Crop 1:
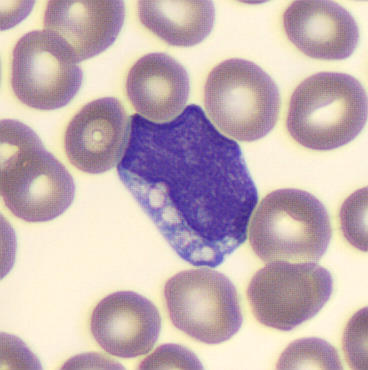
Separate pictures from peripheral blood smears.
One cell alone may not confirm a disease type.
Myeloblast.
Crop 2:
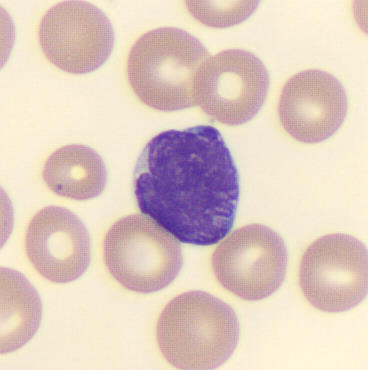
Lymphoblast.
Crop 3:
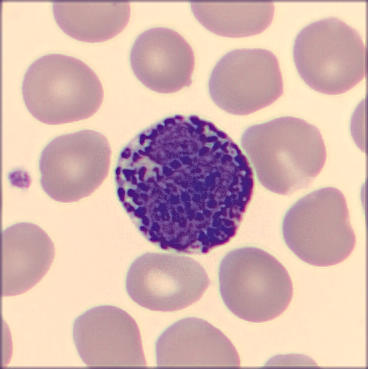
Basophil.
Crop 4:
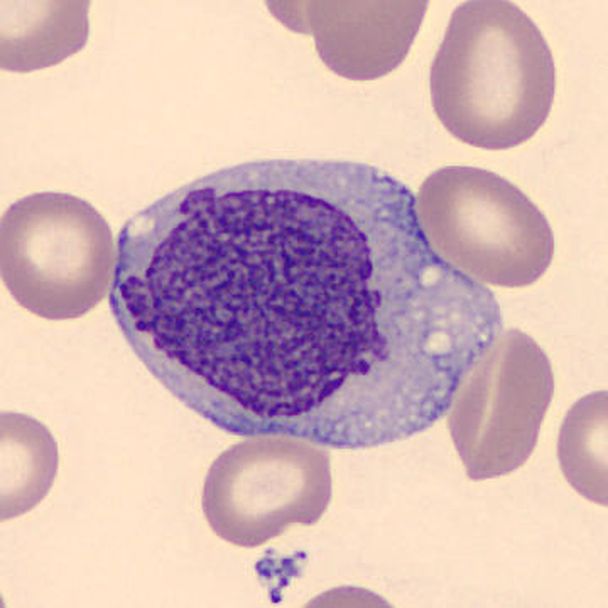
Monoblast.
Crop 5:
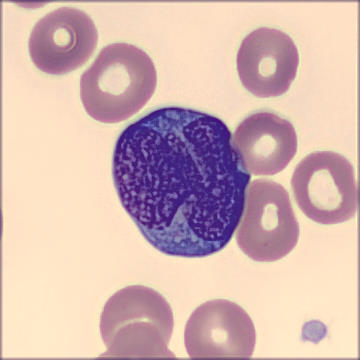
Undifferentiated blast.
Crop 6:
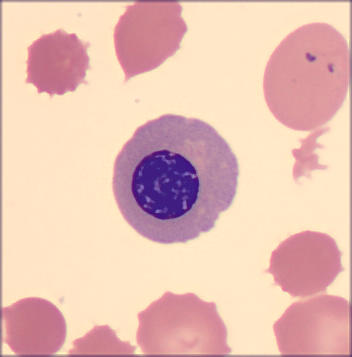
Erythroblast.
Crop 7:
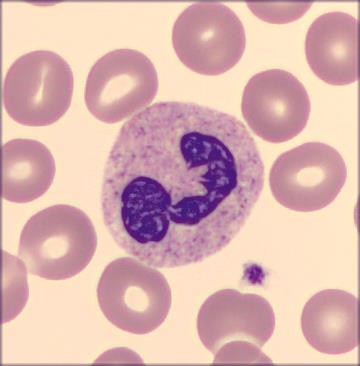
Neutrophil.
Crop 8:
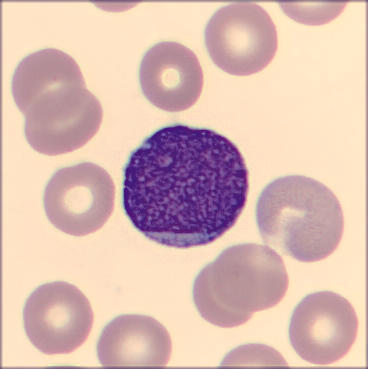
Myeloblast.